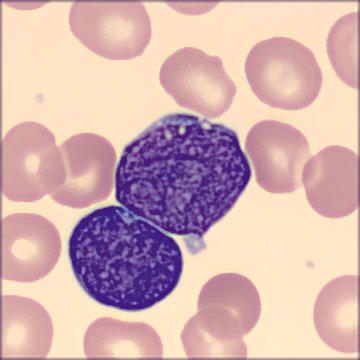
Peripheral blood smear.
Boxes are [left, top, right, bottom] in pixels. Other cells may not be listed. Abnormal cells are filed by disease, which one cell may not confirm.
Undifferentiated blast: [51, 204, 191, 306]
Undifferentiated blast: [115, 111, 251, 242]